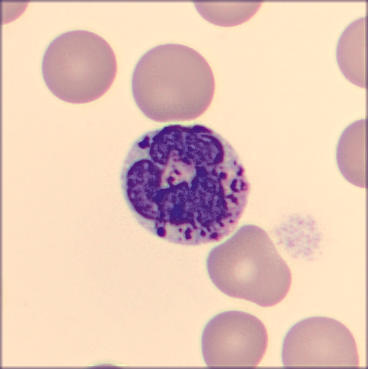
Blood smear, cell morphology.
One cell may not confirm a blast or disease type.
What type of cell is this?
Basophil.